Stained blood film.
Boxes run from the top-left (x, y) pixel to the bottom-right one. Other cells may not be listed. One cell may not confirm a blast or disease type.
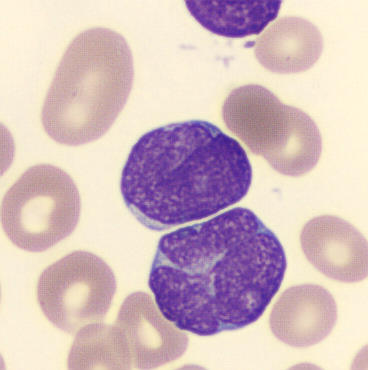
Mantle cell lymphoma cell: (119, 117) to (253, 233)
Mantle cell lymphoma cell: (145, 208) to (289, 336)